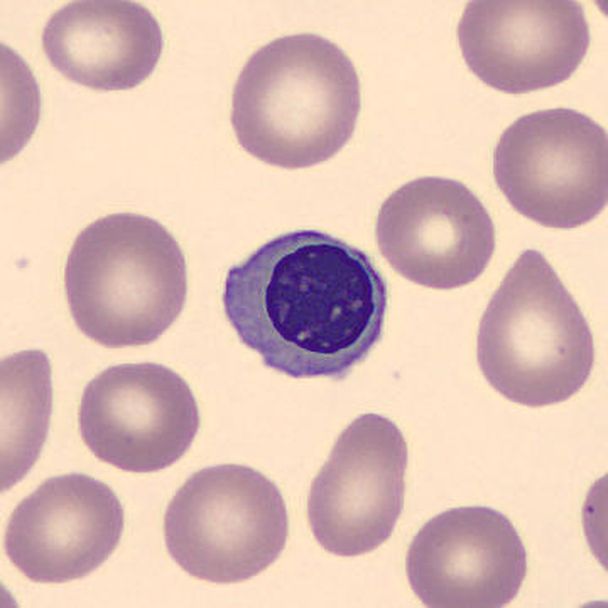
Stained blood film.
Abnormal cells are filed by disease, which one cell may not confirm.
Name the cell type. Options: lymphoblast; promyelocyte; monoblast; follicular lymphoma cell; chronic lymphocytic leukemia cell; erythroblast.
The cell is an erythroblast.